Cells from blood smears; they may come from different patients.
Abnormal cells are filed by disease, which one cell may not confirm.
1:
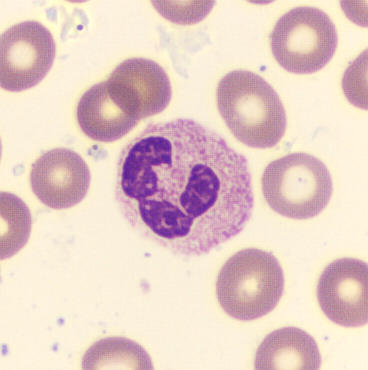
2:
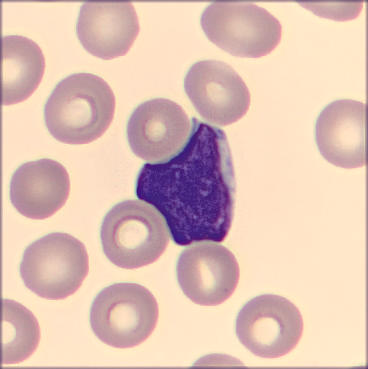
1: neutrophil
2: chronic lymphocytic leukemia cell